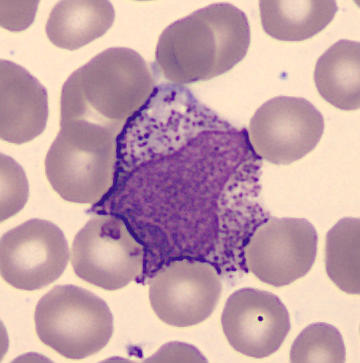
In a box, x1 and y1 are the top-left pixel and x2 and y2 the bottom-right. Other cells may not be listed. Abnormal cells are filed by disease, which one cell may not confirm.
Peripheral blood smear.
Promyelocyte: x1=96 y1=84 x2=265 y2=287